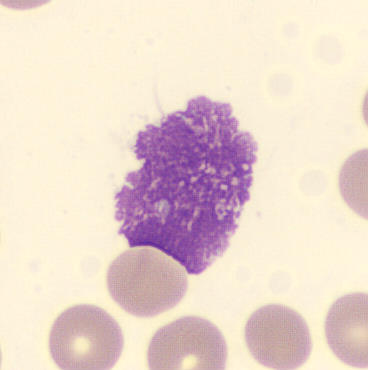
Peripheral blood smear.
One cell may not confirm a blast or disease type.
Lysed cell.